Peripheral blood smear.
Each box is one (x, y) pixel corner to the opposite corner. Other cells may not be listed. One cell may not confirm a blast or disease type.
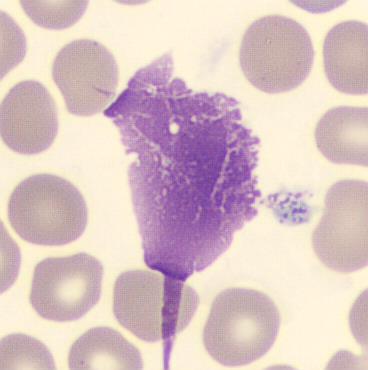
Lysed cell: (101, 48) to (264, 281)